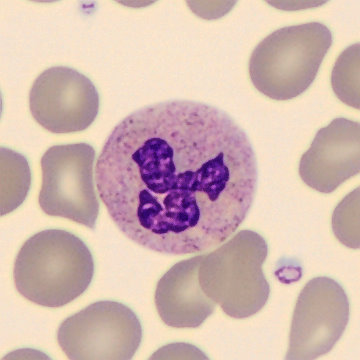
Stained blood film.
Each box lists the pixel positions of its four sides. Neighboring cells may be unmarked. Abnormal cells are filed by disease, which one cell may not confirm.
left=93, top=96, right=260, bottom=257: neutrophil